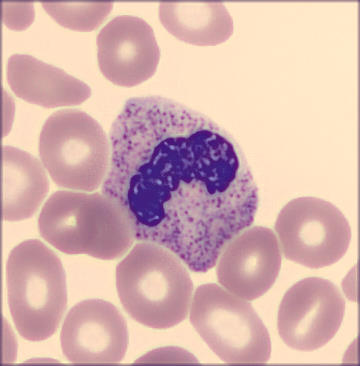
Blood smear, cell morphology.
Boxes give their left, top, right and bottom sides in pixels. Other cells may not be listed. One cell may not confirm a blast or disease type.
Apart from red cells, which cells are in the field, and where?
Neutrophil: left=101, top=97, right=258, bottom=273